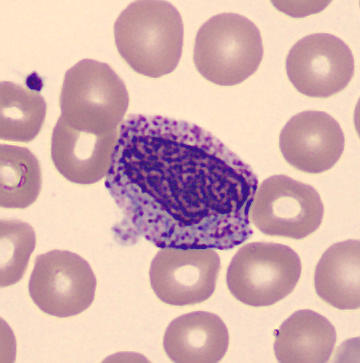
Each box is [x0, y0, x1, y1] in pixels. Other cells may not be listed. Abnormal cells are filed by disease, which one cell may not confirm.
Microscope photo of a blood film.
[101, 112, 259, 254]: metamyelocyte